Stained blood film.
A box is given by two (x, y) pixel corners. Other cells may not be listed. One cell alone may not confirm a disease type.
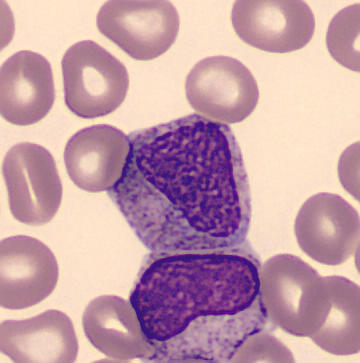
Myelocyte: (104, 113)-(254, 255)